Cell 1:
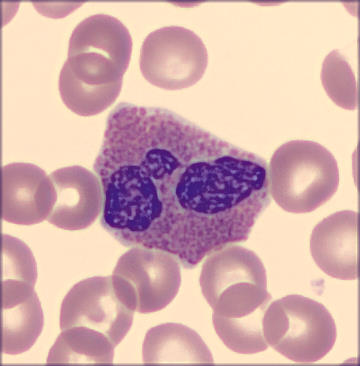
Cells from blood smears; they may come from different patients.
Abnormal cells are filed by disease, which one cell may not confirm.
Eosinophil.
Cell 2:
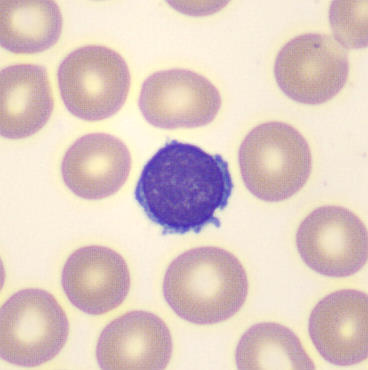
Chronic lymphocytic leukemia cell.